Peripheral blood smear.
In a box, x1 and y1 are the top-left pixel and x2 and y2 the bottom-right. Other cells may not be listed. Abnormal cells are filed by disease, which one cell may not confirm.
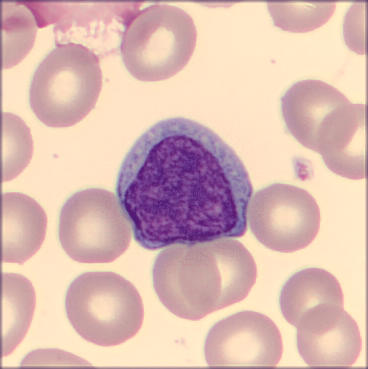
Lymphocyte: x1=115 y1=114 x2=252 y2=253